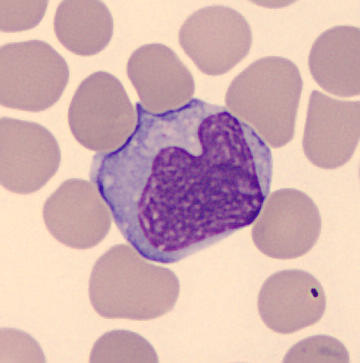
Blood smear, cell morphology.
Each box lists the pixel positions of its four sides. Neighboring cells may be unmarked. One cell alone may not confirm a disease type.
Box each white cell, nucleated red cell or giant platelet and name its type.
Hyperbasophilic/activated lymphocyte: left=92, top=95, right=272, bottom=264